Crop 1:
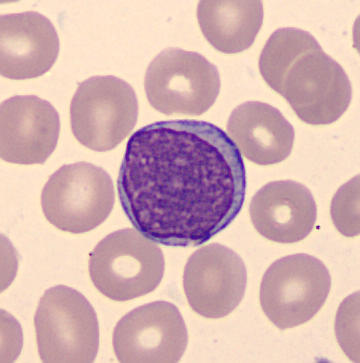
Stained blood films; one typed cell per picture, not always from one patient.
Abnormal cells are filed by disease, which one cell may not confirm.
Mantle cell lymphoma cell.
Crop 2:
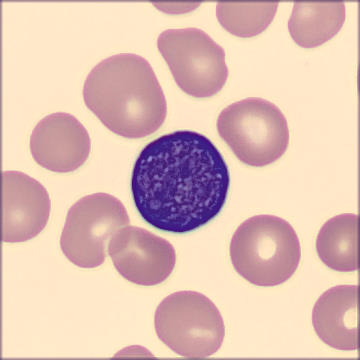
Undifferentiated blast.
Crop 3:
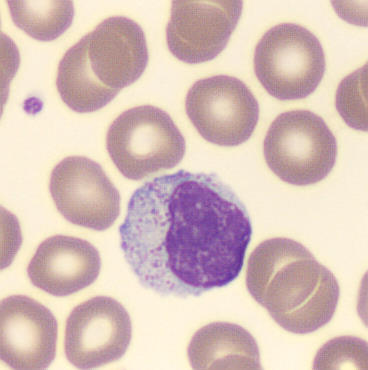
Large granular lymphocyte.
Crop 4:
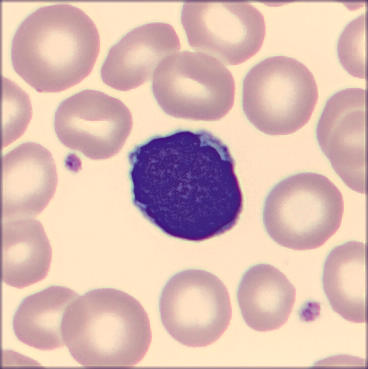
Sézary cell.